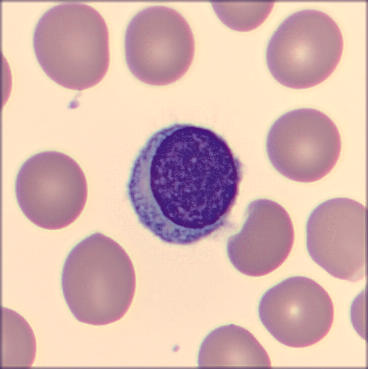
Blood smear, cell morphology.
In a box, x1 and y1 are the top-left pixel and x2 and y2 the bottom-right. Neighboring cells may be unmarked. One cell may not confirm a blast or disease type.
Lymphocyte: x1=126 y1=120 x2=242 y2=245